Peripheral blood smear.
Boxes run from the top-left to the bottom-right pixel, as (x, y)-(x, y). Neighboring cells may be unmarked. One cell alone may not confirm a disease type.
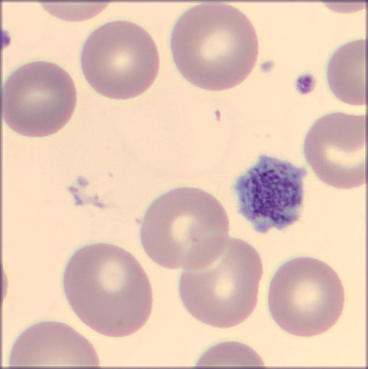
(232, 157)-(307, 232): giant platelet